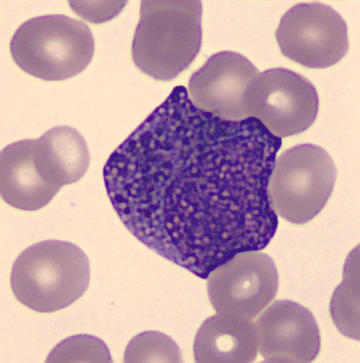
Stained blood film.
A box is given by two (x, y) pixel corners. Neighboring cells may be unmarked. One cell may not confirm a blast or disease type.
Monocyte: (99, 85)-(280, 280)